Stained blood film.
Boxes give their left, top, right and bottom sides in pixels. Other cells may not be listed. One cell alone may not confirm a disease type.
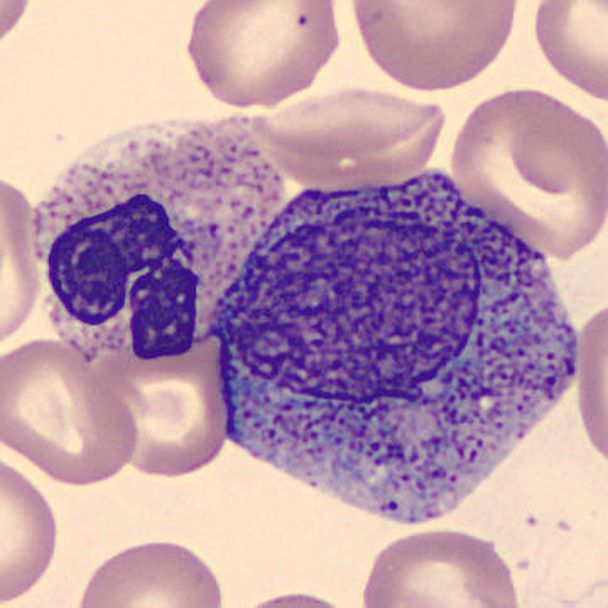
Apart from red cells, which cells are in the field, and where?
Neutrophil: left=33, top=113, right=278, bottom=454
Promyelocyte: left=208, top=166, right=570, bottom=526